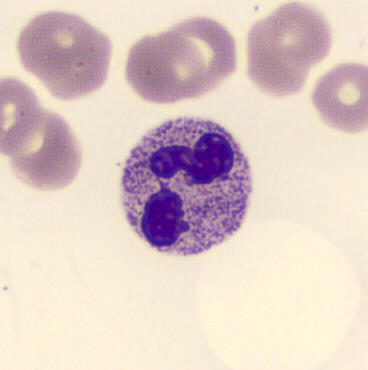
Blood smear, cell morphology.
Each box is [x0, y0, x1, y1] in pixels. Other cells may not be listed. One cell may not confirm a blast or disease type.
[117, 114, 257, 261]: neutrophil